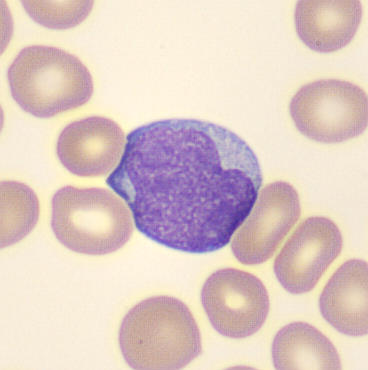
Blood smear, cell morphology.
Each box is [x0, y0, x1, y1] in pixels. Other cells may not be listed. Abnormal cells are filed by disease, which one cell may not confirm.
[107, 111, 265, 255]: undifferentiated blast